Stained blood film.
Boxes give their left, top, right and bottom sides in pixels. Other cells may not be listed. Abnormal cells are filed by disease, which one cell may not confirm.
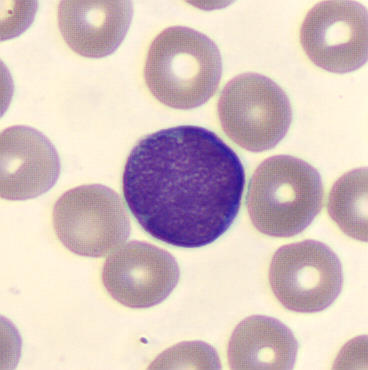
left=120, top=123, right=248, bottom=249: undifferentiated blast